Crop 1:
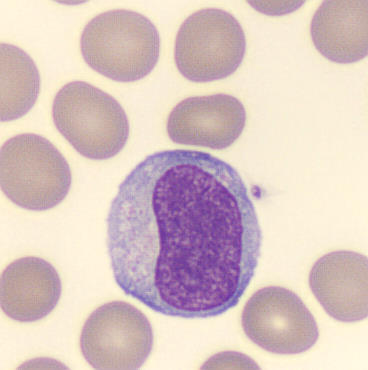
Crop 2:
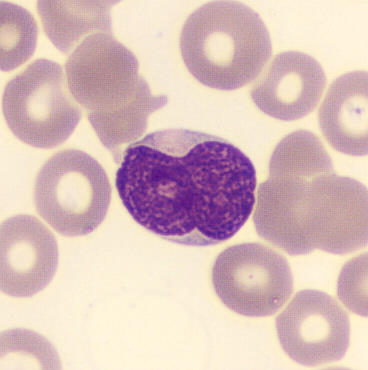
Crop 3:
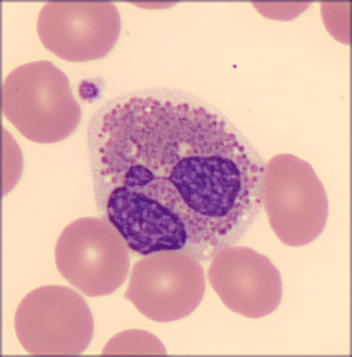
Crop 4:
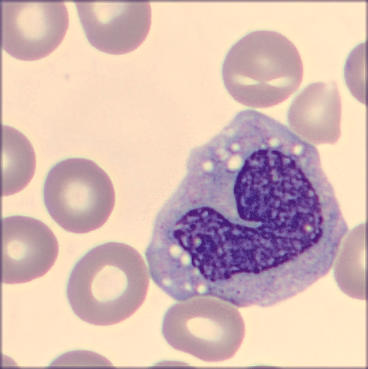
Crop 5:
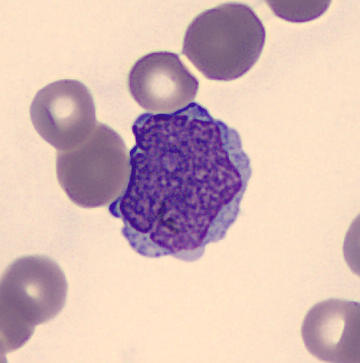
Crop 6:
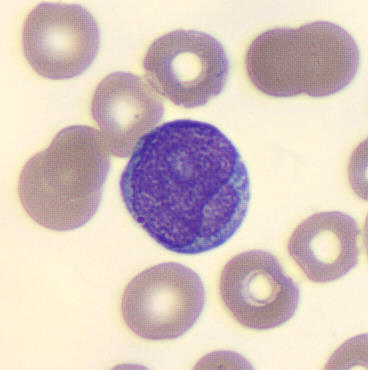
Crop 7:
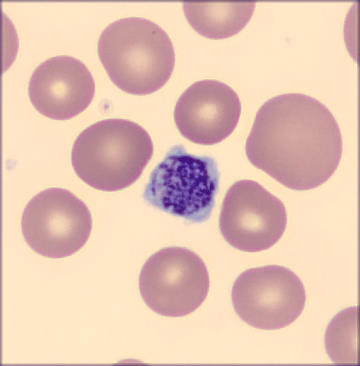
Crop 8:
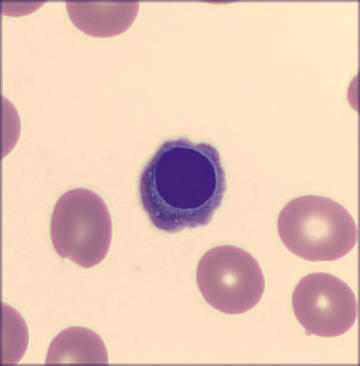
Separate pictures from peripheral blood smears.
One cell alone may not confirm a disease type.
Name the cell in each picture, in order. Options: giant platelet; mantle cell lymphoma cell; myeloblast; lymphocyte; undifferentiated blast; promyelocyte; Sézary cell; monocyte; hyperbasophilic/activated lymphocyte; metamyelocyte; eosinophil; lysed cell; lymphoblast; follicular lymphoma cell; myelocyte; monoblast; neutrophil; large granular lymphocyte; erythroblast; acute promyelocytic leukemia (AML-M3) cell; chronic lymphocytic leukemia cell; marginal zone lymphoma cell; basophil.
Crop 1: hyperbasophilic/activated lymphocyte
Crop 2: myeloblast
Crop 3: eosinophil
Crop 4: monocyte
Crop 5: lymphoblast
Crop 6: myeloblast
Crop 7: giant platelet
Crop 8: erythroblast